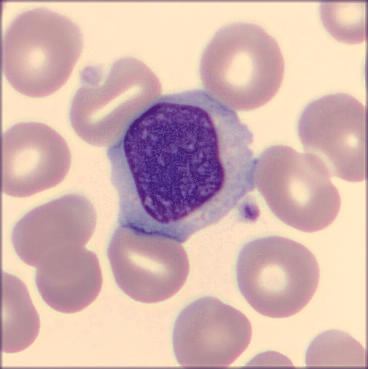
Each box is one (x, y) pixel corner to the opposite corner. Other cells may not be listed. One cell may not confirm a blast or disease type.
Peripheral blood smear.
(105, 88) to (255, 243): hyperbasophilic/activated lymphocyte